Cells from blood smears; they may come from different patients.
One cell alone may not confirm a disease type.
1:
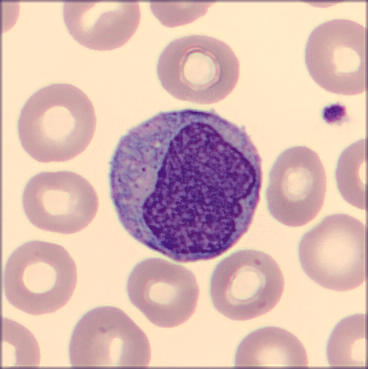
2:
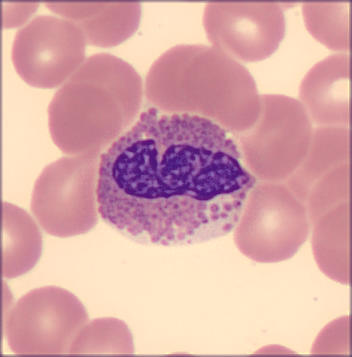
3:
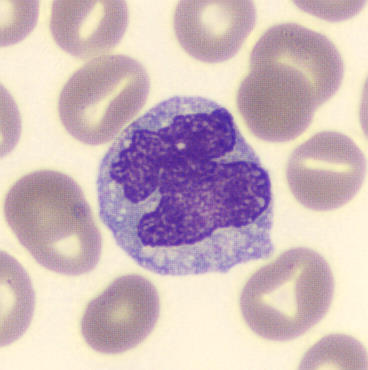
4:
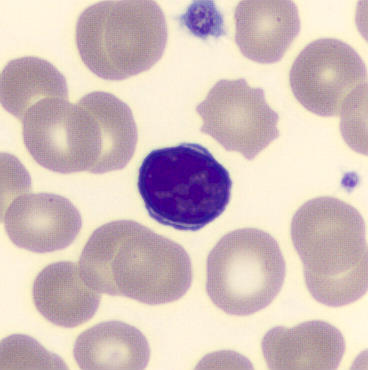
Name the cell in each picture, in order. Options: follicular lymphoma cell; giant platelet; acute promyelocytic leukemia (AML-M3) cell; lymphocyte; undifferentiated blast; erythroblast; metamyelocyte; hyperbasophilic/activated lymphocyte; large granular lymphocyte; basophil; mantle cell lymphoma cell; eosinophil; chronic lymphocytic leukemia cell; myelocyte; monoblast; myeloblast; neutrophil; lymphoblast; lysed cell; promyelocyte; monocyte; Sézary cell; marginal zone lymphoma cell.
1: monocyte
2: eosinophil
3: monocyte
4: chronic lymphocytic leukemia cell